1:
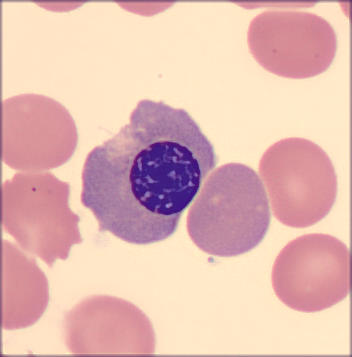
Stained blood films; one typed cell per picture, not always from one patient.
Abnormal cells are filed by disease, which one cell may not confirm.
Erythroblast.
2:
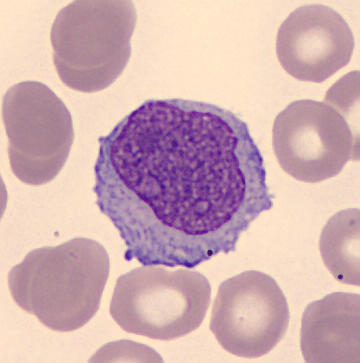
Mantle cell lymphoma cell.